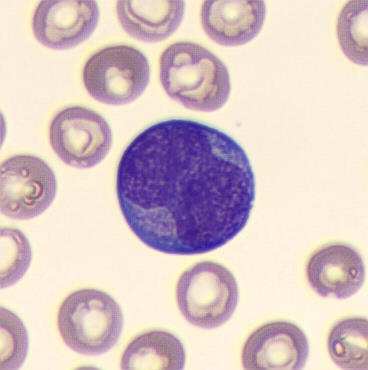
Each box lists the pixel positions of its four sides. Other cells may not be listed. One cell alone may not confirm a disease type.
Blood smear, cell morphology.
left=111, top=115, right=261, bottom=260: acute promyelocytic leukemia (AML-M3) cell